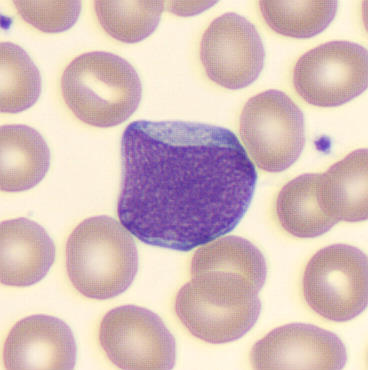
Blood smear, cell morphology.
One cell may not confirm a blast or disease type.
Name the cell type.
Mantle cell lymphoma cell.